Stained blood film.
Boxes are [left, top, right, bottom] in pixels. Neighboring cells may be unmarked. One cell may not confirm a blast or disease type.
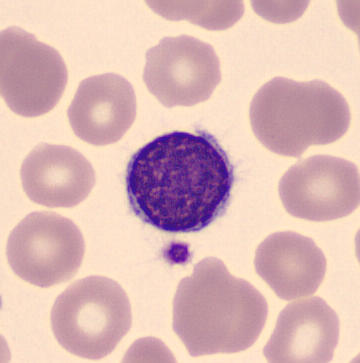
Marginal zone lymphoma cell: [123, 127, 236, 235]